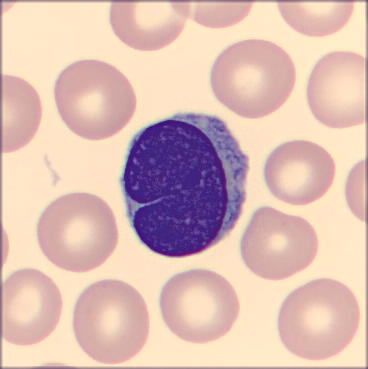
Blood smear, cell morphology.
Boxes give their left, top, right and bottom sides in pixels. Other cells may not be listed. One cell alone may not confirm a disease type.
Sézary cell: left=119, top=107, right=249, bottom=259